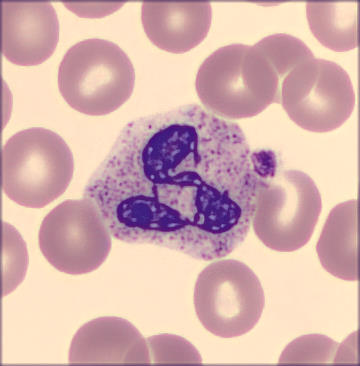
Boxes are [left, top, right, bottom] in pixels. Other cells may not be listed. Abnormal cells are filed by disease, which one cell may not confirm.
Microscope photo of a blood film.
Neutrophil: [83, 103, 257, 261]